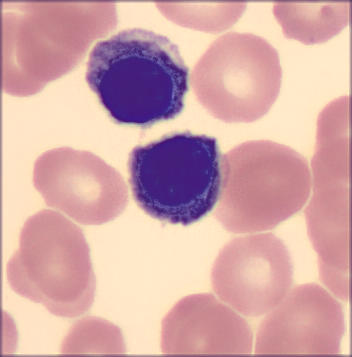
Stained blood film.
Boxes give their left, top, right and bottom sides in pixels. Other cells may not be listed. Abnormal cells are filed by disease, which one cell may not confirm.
left=86, top=26, right=190, bottom=126: erythroblast
left=130, top=128, right=223, bottom=224: erythroblast